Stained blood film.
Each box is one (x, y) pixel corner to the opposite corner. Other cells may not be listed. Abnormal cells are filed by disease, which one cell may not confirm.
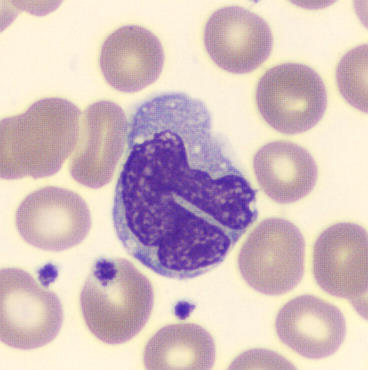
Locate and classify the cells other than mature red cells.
Monocyte: (111, 90) to (258, 283)